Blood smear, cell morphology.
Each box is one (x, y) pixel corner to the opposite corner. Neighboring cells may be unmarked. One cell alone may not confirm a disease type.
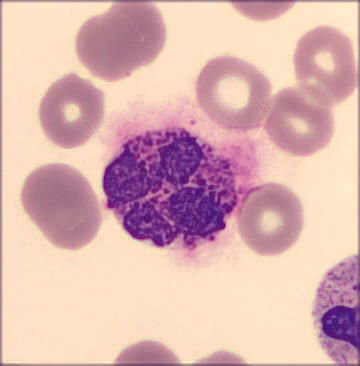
Basophil: (97, 96) to (257, 271)
Basophil: (309, 247) to (359, 364)